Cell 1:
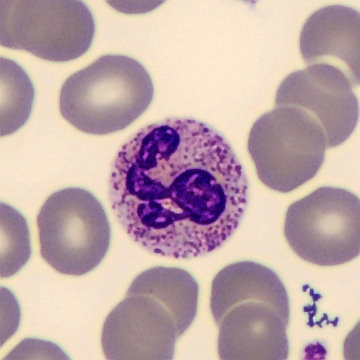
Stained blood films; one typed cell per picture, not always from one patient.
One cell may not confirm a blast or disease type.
Neutrophil.
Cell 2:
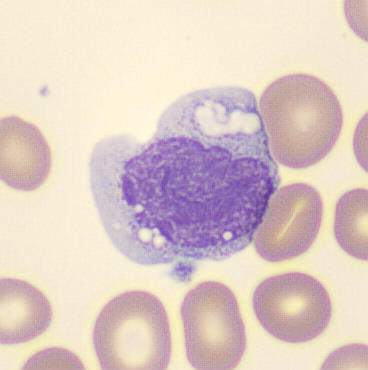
Monocyte.